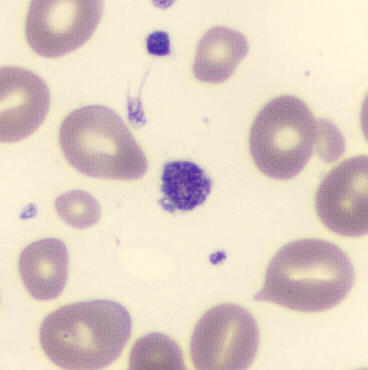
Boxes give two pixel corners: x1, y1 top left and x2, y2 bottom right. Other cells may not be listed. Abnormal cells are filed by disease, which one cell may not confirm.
Microscope photo of a blood film.
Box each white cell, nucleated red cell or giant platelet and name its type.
Giant platelet: x1=153 y1=152 x2=214 y2=207